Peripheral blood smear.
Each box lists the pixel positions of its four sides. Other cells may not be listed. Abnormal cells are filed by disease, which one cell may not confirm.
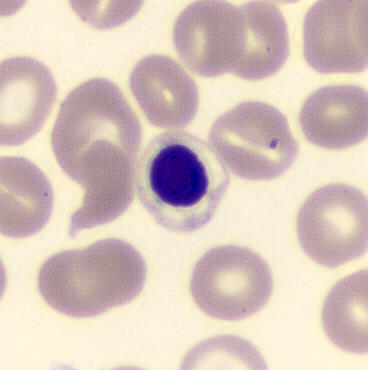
Erythroblast: left=135, top=129, right=228, bottom=234